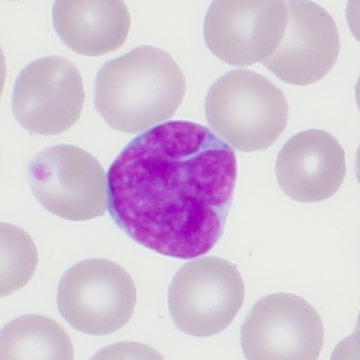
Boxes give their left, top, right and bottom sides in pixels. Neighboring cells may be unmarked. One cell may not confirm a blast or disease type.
Microscope photo of a blood film.
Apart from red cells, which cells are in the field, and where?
Follicular lymphoma cell: left=102, top=116, right=240, bottom=261